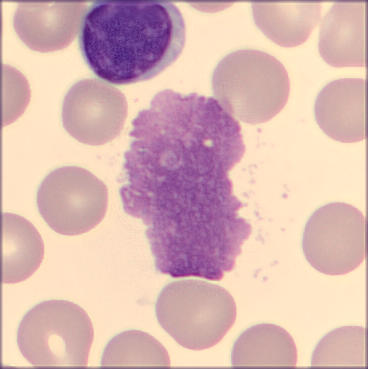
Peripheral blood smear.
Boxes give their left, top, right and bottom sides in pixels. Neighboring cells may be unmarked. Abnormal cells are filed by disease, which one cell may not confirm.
left=71, top=10, right=185, bottom=80: marginal zone lymphoma cell
left=118, top=89, right=248, bottom=284: lysed cell